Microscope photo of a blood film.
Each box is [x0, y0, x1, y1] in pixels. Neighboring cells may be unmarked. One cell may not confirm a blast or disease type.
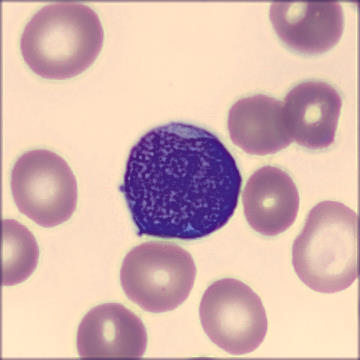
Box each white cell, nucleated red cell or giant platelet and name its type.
Undifferentiated blast: [118, 119, 243, 242]